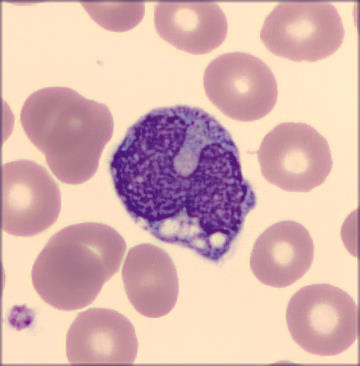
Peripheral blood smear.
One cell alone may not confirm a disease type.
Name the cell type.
The cell is a monocyte.